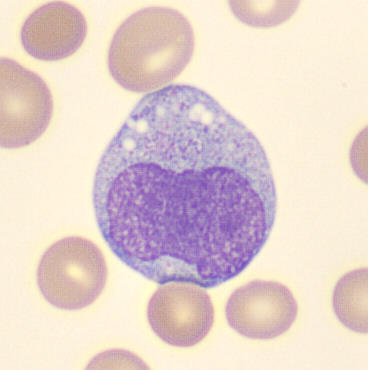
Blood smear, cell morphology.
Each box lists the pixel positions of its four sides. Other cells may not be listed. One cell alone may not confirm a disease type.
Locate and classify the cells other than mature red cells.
Monocyte: left=89, top=75, right=280, bottom=291